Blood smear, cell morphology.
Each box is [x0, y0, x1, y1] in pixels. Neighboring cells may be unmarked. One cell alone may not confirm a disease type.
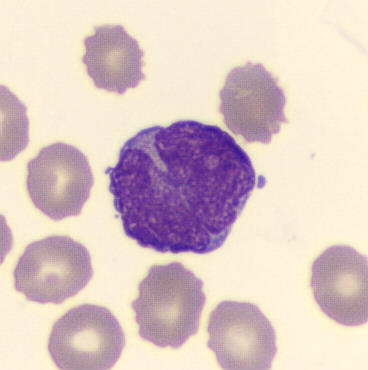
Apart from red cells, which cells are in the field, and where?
Acute promyelocytic leukemia (AML-M3) cell: [102, 118, 256, 260]